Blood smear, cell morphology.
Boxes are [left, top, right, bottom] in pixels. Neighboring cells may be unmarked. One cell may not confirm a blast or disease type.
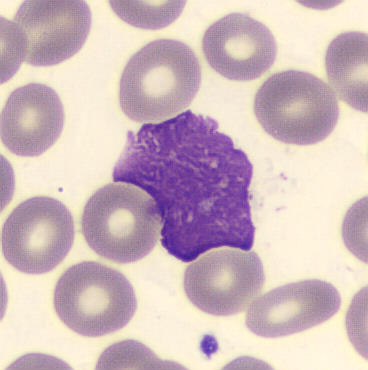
Lysed cell: [112, 106, 258, 261]